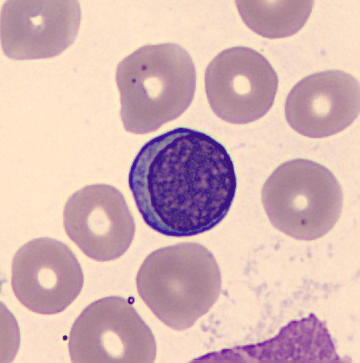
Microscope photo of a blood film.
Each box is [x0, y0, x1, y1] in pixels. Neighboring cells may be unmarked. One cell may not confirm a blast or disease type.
Chronic lymphocytic leukemia cell: [127, 124, 238, 238]